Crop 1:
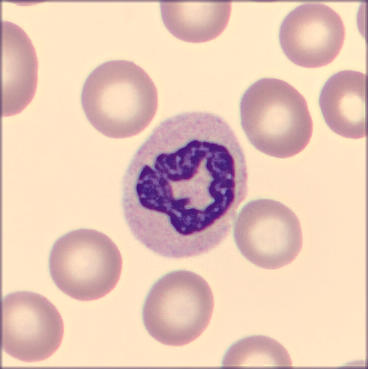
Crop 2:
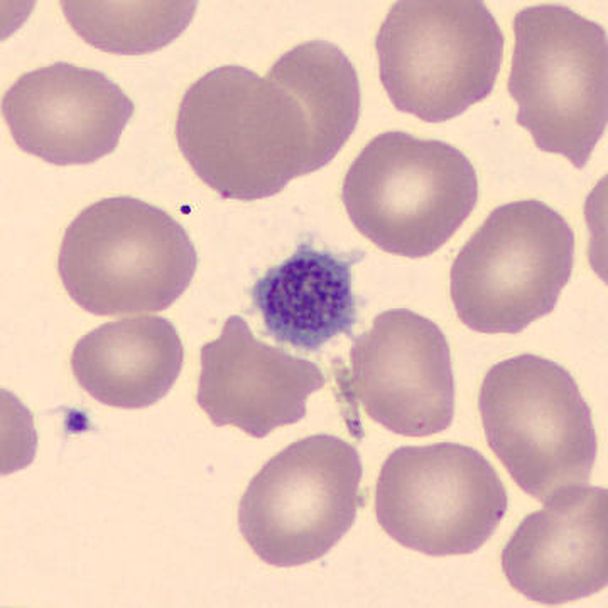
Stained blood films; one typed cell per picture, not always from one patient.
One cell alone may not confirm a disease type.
Crop 1: neutrophil
Crop 2: giant platelet